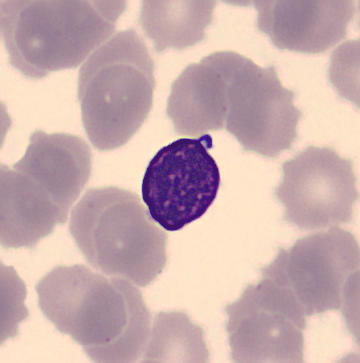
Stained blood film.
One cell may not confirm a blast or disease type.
Follicular lymphoma cell.